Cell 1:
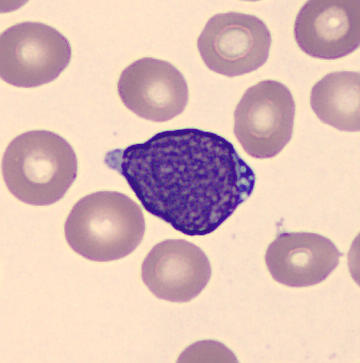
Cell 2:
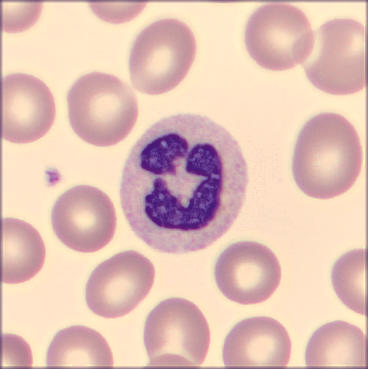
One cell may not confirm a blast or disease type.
Stained blood films; one typed cell per picture, not always from one patient.
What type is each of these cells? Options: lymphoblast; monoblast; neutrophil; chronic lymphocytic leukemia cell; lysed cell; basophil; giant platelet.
Cell 1: lymphoblast
Cell 2: neutrophil